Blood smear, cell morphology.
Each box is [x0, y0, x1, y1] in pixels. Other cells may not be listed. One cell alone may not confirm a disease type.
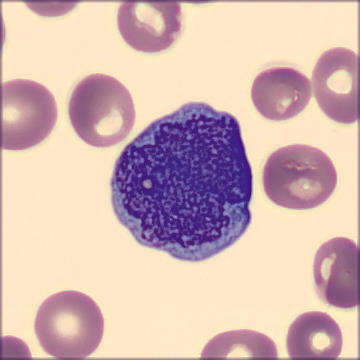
Acute promyelocytic leukemia (AML-M3) cell: [109, 101, 255, 263]